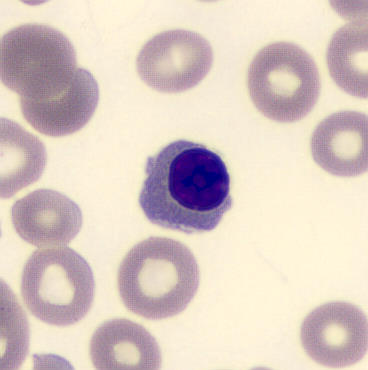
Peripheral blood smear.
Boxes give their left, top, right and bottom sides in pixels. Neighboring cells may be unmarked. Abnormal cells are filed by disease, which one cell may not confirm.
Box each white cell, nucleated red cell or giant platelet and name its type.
Erythroblast: left=138, top=135, right=233, bottom=235